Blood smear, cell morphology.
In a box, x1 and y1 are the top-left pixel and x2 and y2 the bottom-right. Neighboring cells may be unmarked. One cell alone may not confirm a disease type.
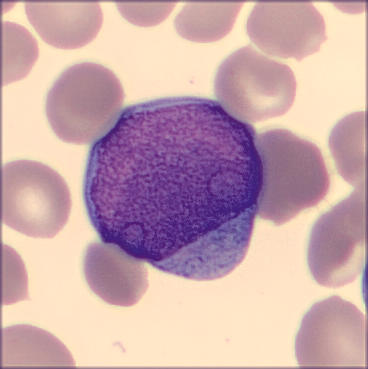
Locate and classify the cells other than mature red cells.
Myeloblast: x1=81 y1=94 x2=263 y2=282